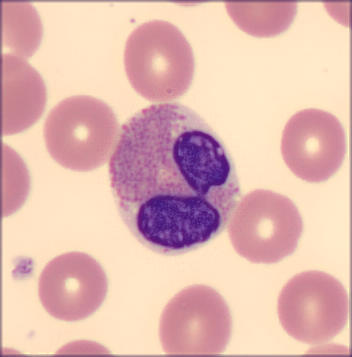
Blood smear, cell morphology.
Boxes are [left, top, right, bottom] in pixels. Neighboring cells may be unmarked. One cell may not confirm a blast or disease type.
Eosinophil: [107, 101, 240, 255]